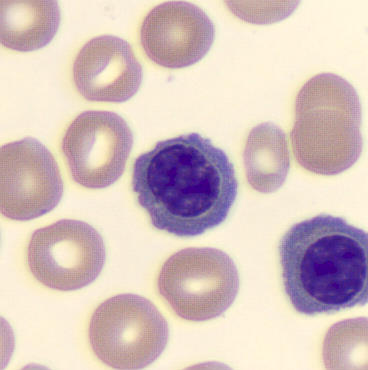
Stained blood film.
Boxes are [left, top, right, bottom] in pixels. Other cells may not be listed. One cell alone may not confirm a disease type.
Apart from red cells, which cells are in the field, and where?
Erythroblast: [131, 128, 241, 239]
Erythroblast: [277, 212, 367, 315]